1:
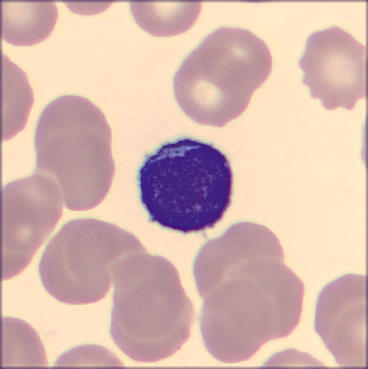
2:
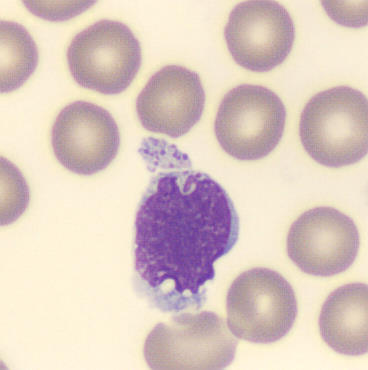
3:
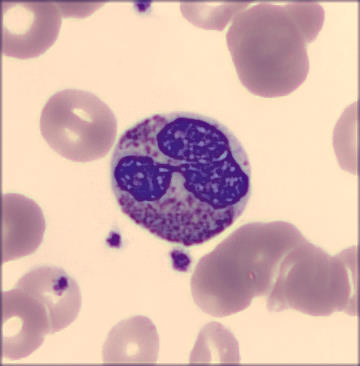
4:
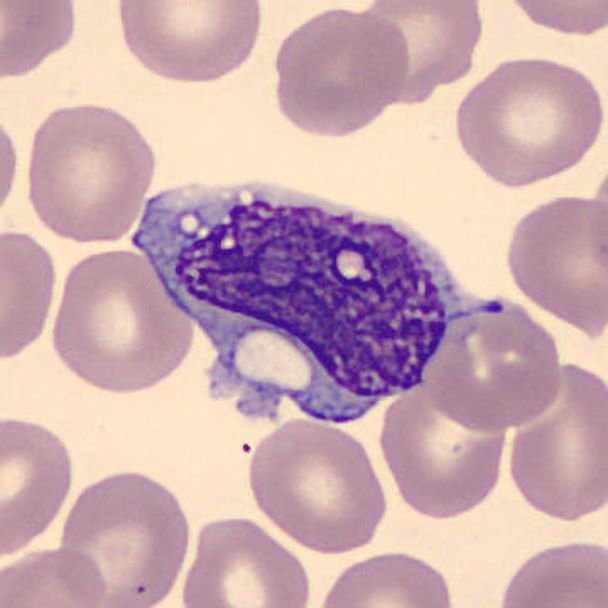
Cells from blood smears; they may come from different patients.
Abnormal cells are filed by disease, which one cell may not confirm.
1: chronic lymphocytic leukemia cell
2: large granular lymphocyte
3: eosinophil
4: monocyte